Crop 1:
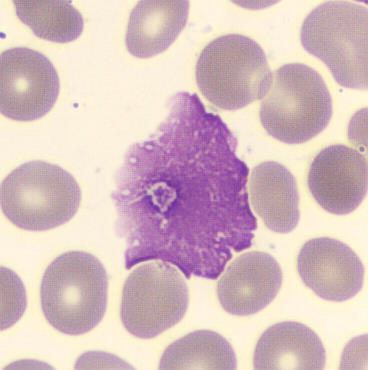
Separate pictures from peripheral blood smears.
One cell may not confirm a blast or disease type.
Lysed cell.
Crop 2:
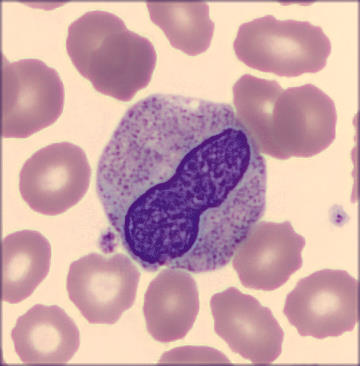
Metamyelocyte.
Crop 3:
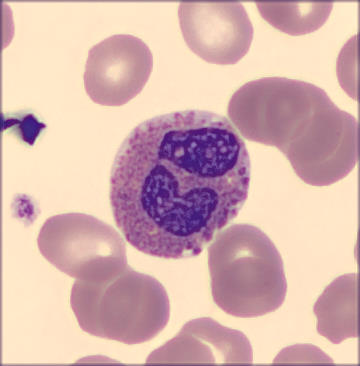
Eosinophil.